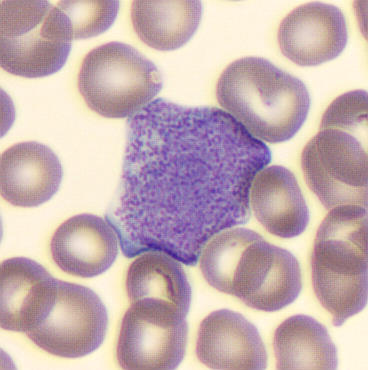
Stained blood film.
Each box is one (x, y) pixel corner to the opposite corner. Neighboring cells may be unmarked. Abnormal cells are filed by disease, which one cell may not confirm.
Promyelocyte: (103, 92) to (271, 266)